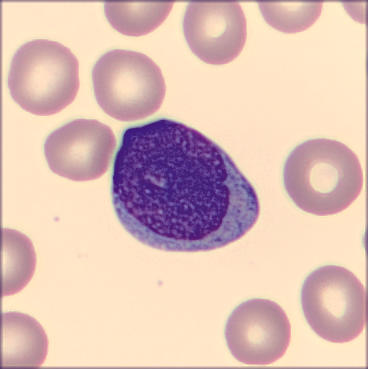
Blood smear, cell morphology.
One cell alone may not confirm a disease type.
Classified as a lymphoblast.